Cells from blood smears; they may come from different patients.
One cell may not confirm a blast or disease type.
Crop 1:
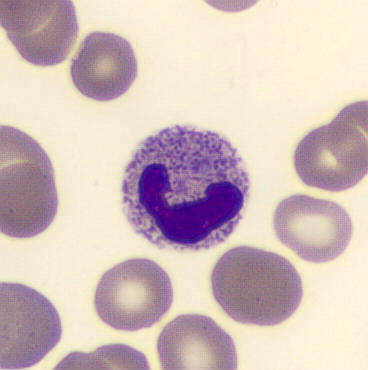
Neutrophil.
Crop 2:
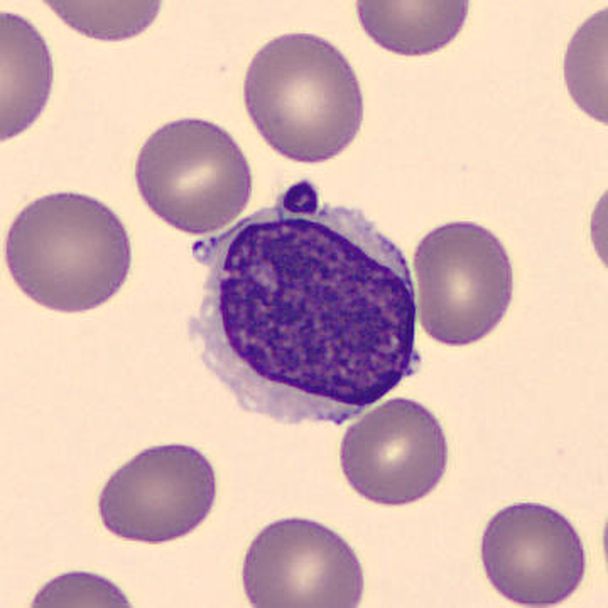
Marginal zone lymphoma cell.
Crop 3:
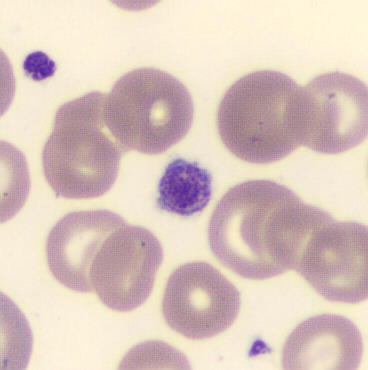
Giant platelet.